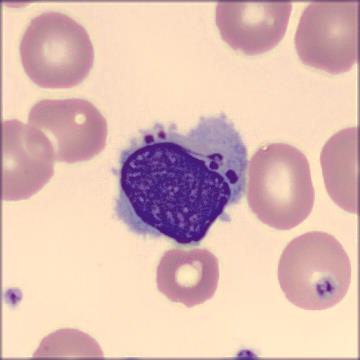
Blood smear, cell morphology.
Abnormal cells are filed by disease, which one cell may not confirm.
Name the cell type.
The cell is a large granular lymphocyte.